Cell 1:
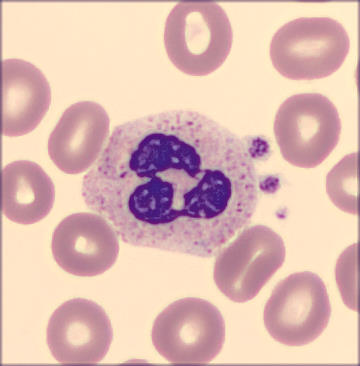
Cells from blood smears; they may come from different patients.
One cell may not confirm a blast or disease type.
Neutrophil.
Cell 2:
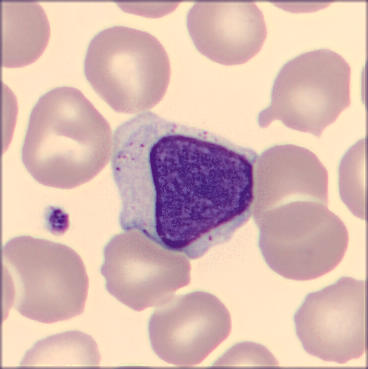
Large granular lymphocyte.
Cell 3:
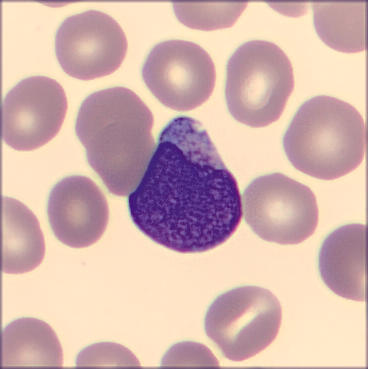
Myeloblast.
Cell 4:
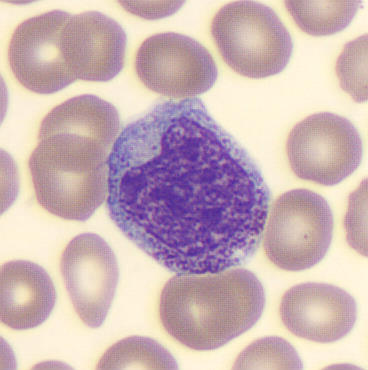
Promyelocyte.